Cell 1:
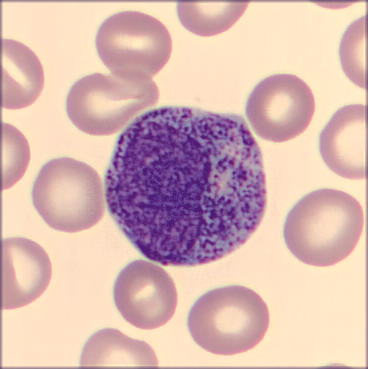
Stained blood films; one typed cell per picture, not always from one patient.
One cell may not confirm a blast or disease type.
Myelocyte.
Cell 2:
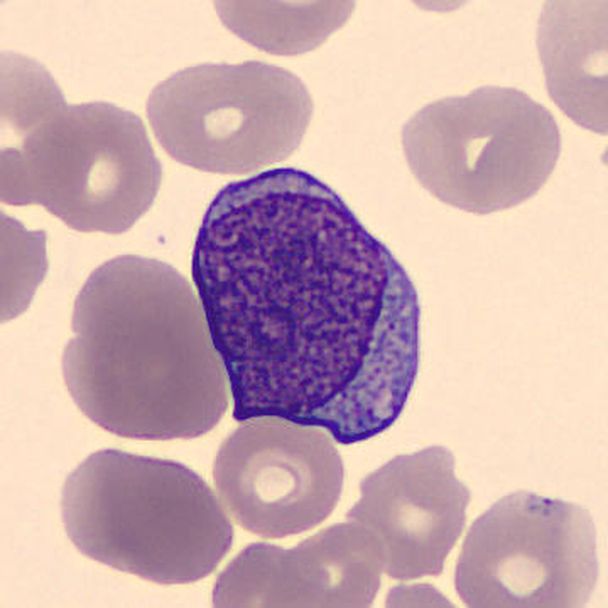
Myeloblast.
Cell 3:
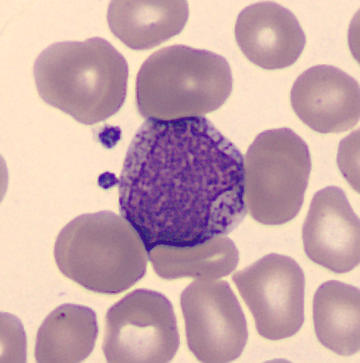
Myelocyte.
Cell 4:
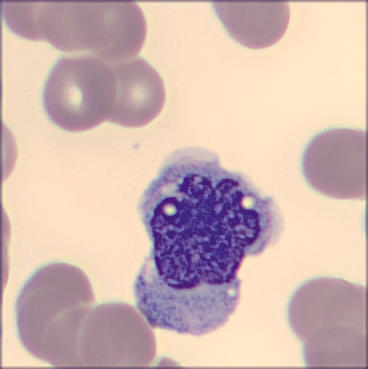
Monocyte.
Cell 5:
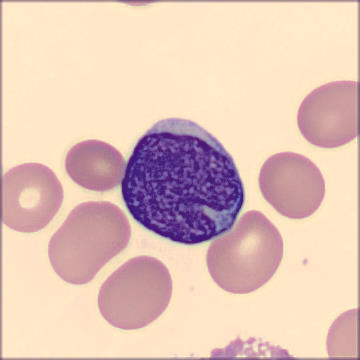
Undifferentiated blast.
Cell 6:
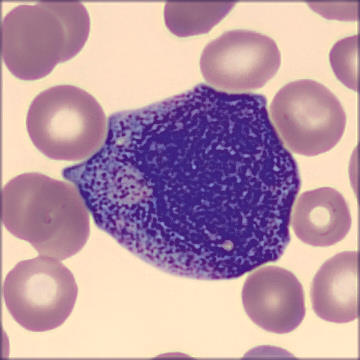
Promyelocyte.
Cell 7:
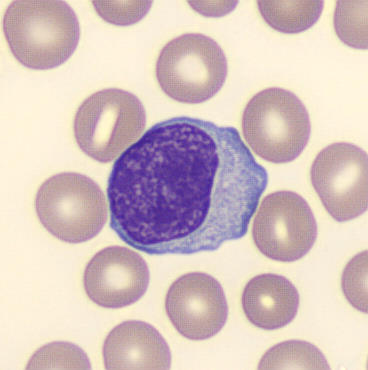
Hyperbasophilic/activated lymphocyte.
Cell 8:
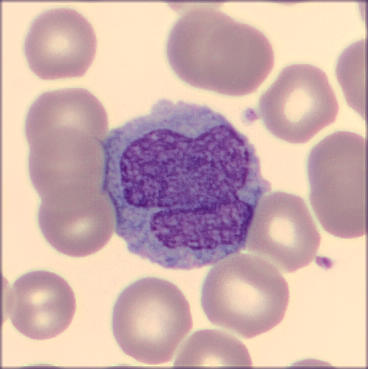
Monocyte.